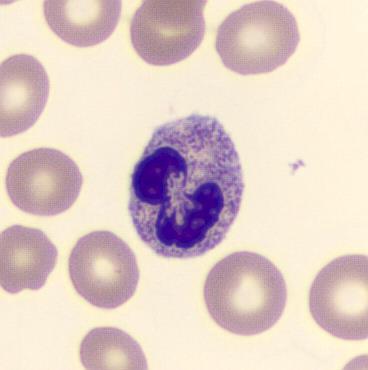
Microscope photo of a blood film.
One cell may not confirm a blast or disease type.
This is a neutrophil.